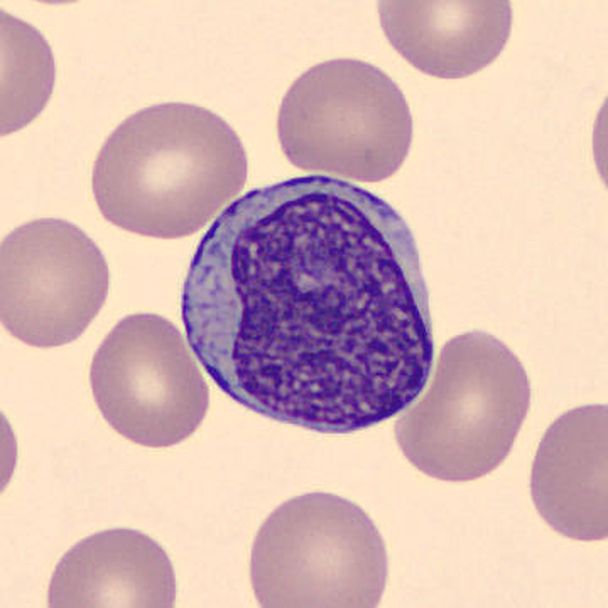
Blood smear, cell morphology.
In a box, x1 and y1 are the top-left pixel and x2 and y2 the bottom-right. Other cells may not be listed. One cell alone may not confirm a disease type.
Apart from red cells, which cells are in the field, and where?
Hyperbasophilic/activated lymphocyte: x1=179 y1=175 x2=436 y2=436